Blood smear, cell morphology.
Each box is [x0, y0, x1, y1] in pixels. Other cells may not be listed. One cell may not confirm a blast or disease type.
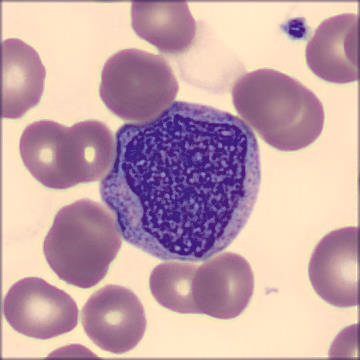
[102, 101, 261, 262]: acute promyelocytic leukemia (AML-M3) cell